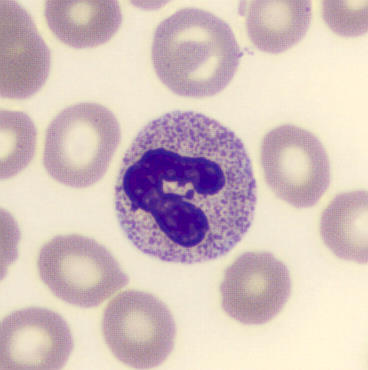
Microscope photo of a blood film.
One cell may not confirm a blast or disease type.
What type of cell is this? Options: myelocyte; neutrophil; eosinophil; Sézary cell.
Neutrophil.